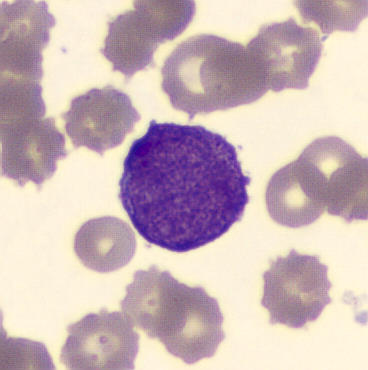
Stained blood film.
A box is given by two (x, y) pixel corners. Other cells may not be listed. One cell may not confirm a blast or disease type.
(116, 120)-(252, 255): acute promyelocytic leukemia (AML-M3) cell